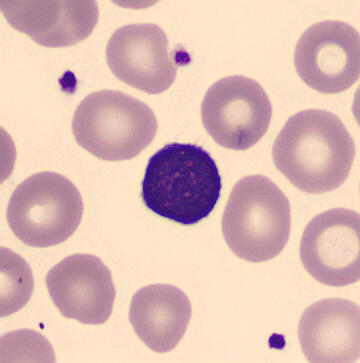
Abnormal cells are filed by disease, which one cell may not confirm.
Peripheral blood smear.
Cell type: chronic lymphocytic leukemia cell.